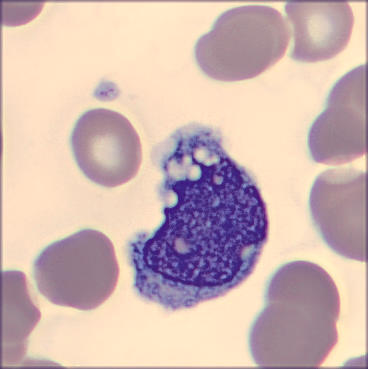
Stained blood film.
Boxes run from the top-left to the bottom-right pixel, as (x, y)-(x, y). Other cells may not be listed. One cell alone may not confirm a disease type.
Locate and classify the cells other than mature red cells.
Monocyte: (124, 121)-(270, 316)